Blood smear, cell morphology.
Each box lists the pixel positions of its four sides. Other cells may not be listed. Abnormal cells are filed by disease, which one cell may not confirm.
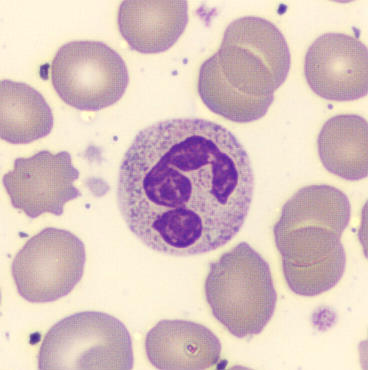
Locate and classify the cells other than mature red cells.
Neutrophil: left=115, top=115, right=258, bottom=261